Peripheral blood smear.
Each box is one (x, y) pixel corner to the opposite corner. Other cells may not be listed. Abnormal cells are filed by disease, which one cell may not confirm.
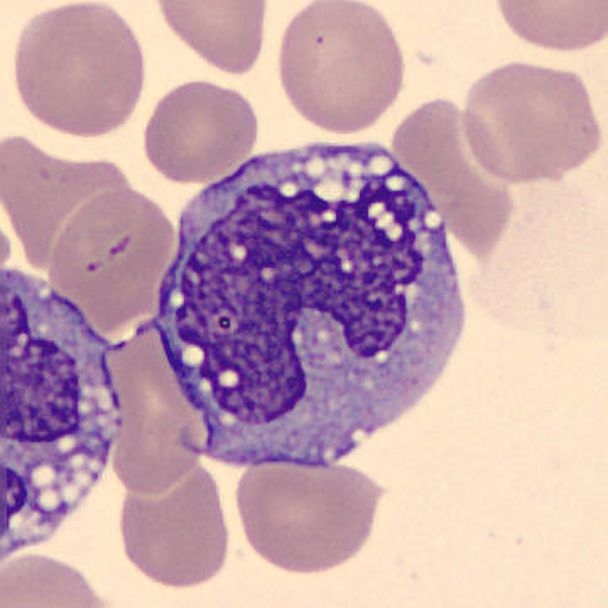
(156, 129) to (467, 475): monocyte